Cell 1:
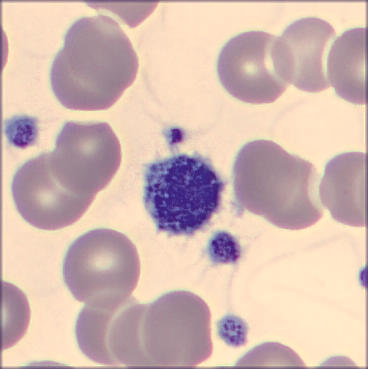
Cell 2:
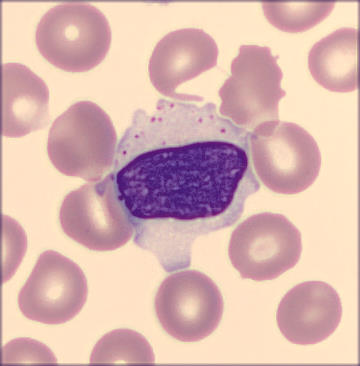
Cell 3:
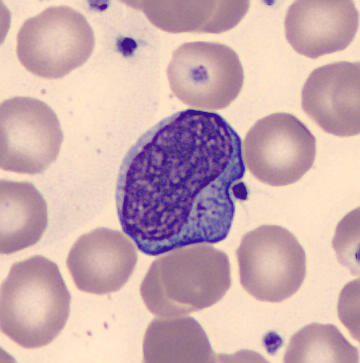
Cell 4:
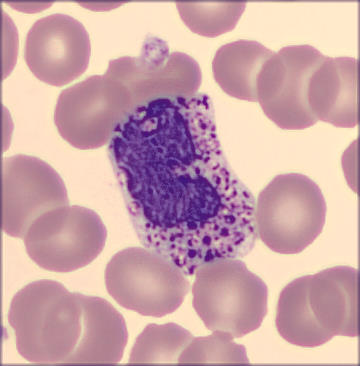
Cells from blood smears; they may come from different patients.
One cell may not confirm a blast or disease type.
Cell 1: giant platelet
Cell 2: large granular lymphocyte
Cell 3: hyperbasophilic/activated lymphocyte
Cell 4: basophil